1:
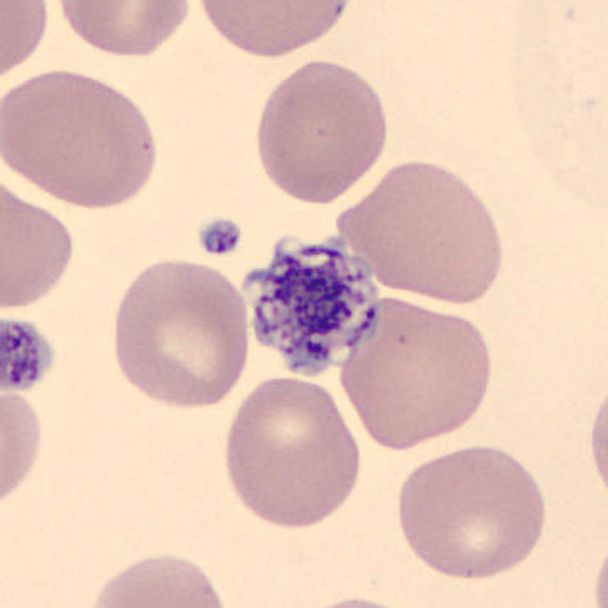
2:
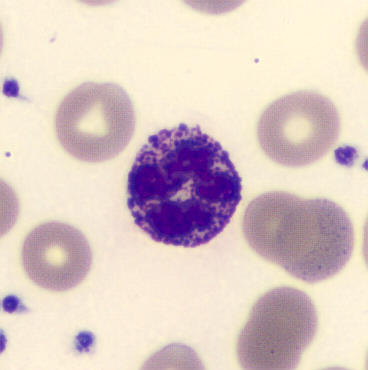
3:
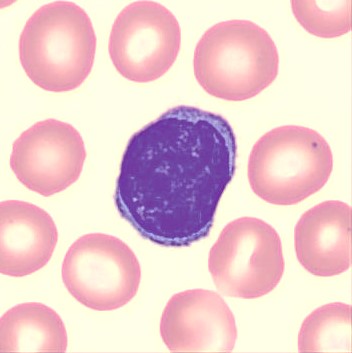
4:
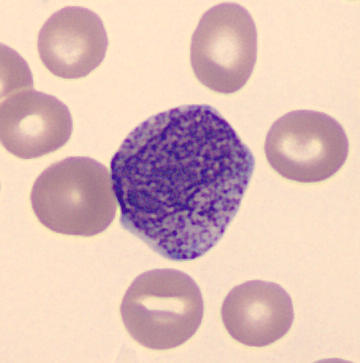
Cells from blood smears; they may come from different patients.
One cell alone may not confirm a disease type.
1: giant platelet
2: basophil
3: lymphocyte
4: promyelocyte